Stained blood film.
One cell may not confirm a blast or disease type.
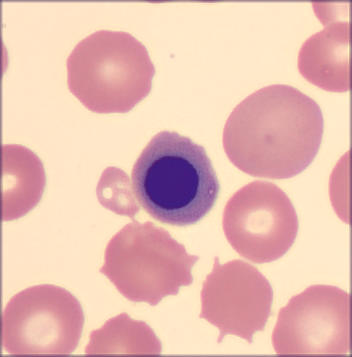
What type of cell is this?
The cell is an erythroblast.